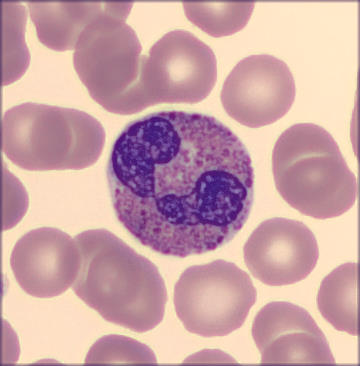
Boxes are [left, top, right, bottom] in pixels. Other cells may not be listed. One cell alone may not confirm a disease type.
Peripheral blood smear.
[105, 105, 256, 256]: eosinophil